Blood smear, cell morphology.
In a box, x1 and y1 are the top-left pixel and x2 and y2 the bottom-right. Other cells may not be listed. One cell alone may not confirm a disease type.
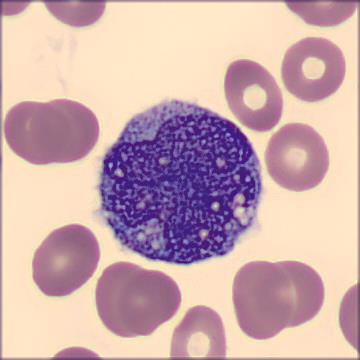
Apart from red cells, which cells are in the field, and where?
Acute promyelocytic leukemia (AML-M3) cell: x1=94 y1=97 x2=264 y2=267